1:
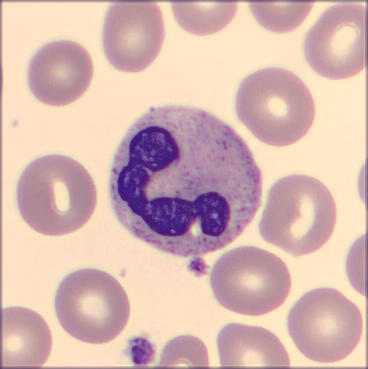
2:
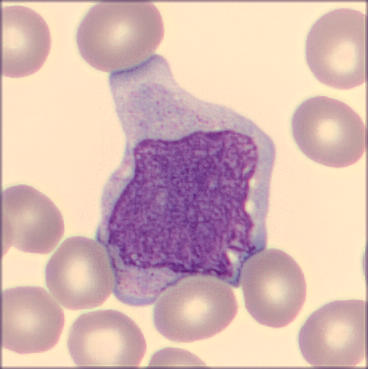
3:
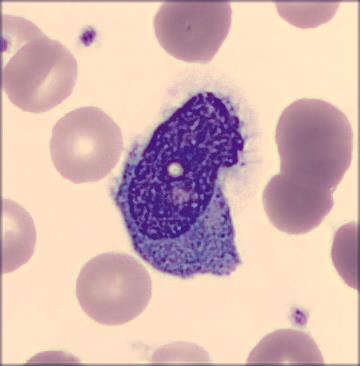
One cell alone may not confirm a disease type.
Cells from blood smears; they may come from different patients.
1: neutrophil
2: acute promyelocytic leukemia (AML-M3) cell
3: monocyte